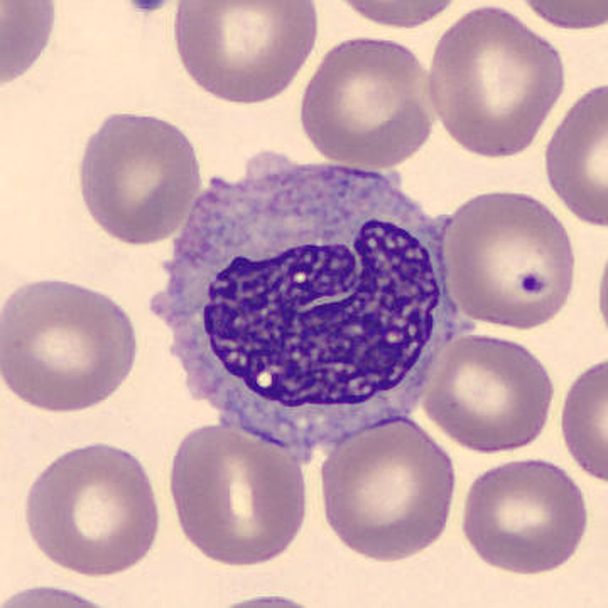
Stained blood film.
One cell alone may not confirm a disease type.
Monocyte.